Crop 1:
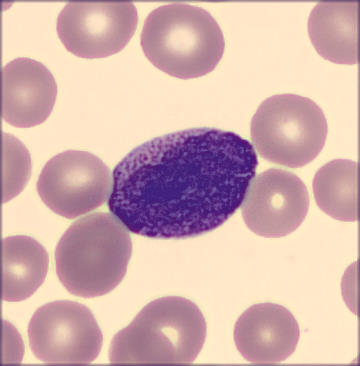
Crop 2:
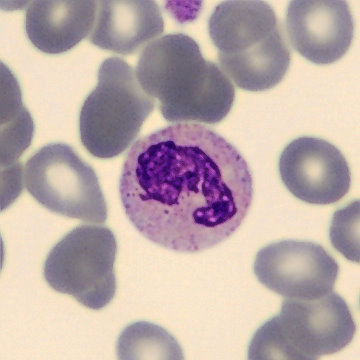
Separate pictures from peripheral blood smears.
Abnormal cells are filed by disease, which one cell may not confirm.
Crop 1: acute promyelocytic leukemia (AML-M3) cell
Crop 2: neutrophil